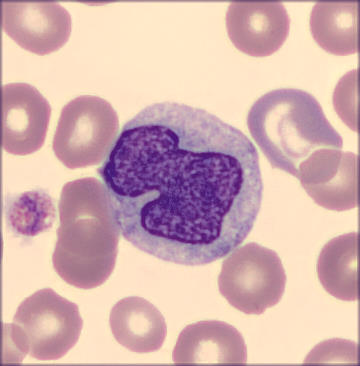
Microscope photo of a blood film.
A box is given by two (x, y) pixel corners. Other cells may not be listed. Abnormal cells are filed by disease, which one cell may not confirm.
Monocyte: (98, 100)-(264, 268)